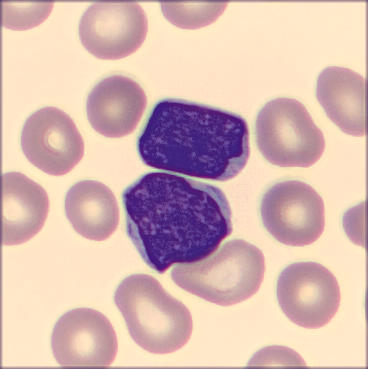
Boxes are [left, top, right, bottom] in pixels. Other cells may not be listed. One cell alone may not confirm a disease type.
Peripheral blood smear.
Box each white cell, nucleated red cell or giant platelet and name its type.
Chronic lymphocytic leukemia cell: [121, 170, 231, 274]
Chronic lymphocytic leukemia cell: [136, 95, 251, 182]